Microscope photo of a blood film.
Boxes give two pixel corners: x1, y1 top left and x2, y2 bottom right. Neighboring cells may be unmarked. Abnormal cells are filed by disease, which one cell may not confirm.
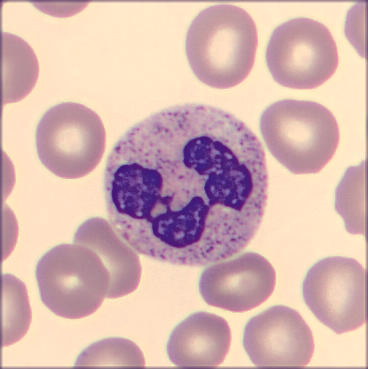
x1=103 y1=101 x2=270 y2=268: neutrophil